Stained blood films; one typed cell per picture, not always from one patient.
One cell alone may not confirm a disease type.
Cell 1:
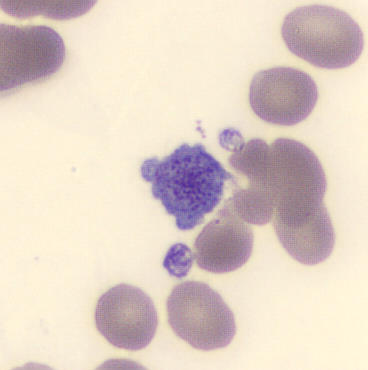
Giant platelet.
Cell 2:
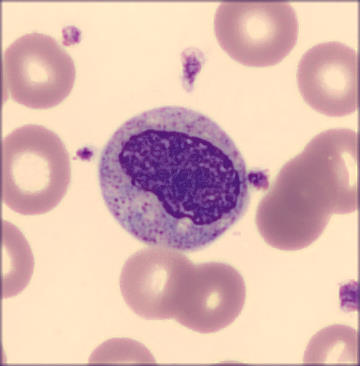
Myelocyte.
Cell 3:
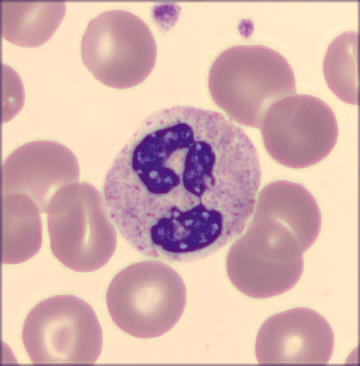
Neutrophil.
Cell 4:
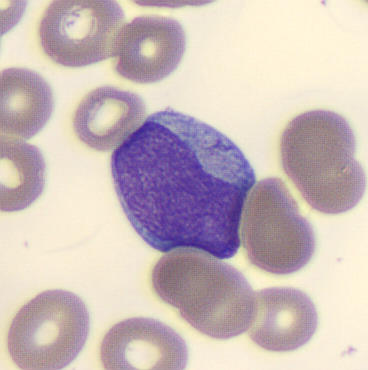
Myeloblast.